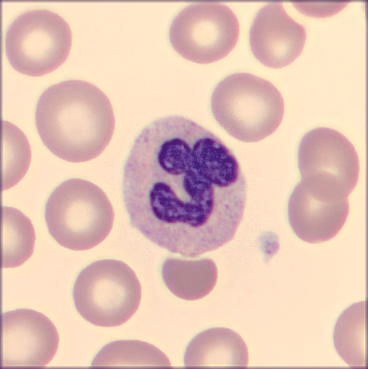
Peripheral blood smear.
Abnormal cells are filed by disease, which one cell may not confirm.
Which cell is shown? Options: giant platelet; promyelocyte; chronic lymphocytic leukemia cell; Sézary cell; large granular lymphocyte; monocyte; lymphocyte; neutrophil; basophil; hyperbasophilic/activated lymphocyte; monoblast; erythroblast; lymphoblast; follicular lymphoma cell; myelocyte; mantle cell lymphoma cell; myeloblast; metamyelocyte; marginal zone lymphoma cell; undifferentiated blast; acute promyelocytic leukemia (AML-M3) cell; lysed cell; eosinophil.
This is a neutrophil.